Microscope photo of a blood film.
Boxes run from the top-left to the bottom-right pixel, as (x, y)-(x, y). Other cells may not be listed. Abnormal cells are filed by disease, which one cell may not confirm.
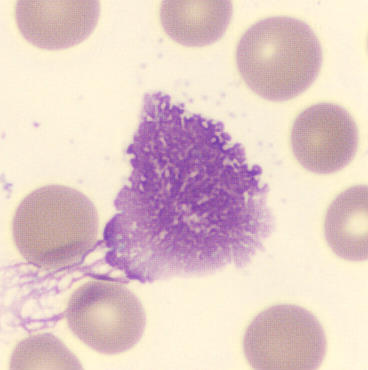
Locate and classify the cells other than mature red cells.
Lysed cell: (101, 91)-(272, 284)